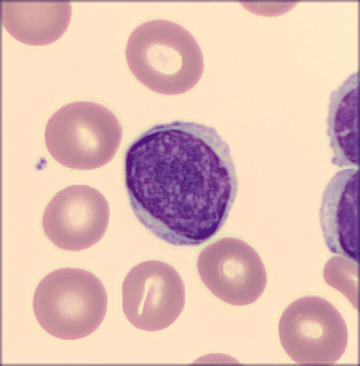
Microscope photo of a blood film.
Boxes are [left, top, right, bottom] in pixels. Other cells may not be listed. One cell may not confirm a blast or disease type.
[123, 118, 237, 249]: chronic lymphocytic leukemia cell
[318, 167, 359, 297]: chronic lymphocytic leukemia cell
[323, 64, 358, 168]: chronic lymphocytic leukemia cell
3 cells are marked: chronic lymphocytic leukemia cell (3).